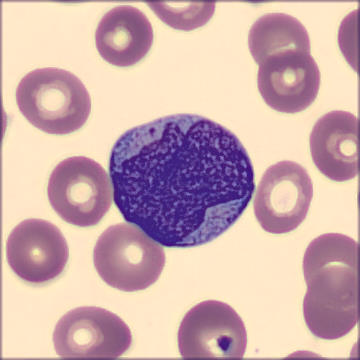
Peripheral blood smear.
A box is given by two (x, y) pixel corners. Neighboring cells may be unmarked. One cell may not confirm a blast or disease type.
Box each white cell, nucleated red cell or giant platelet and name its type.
Acute promyelocytic leukemia (AML-M3) cell: (106, 111)-(257, 252)